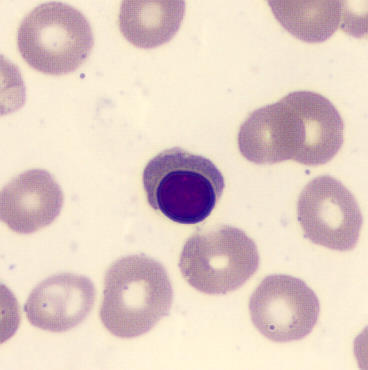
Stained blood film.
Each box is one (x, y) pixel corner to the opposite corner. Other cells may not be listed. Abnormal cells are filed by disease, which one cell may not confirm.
(138, 146) to (226, 224): erythroblast